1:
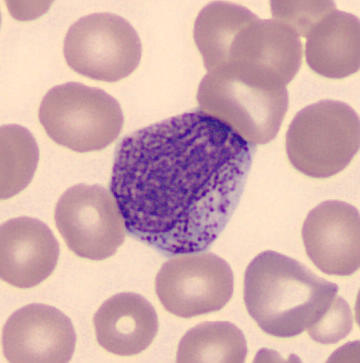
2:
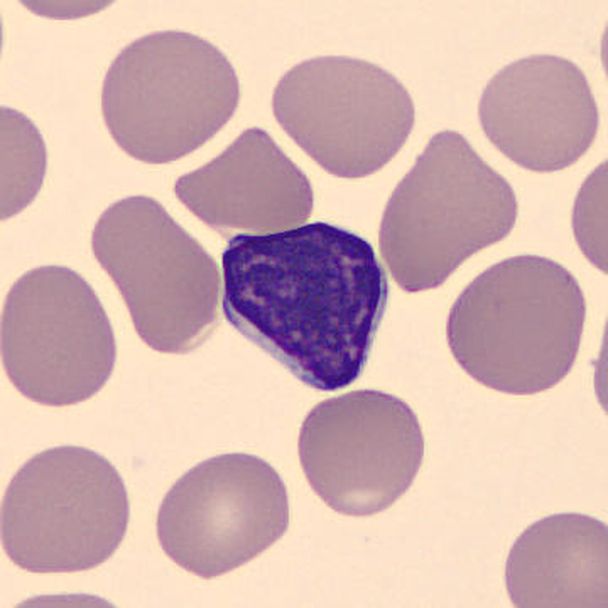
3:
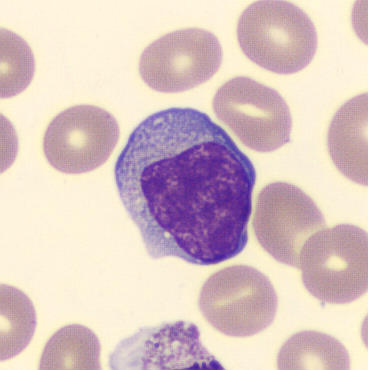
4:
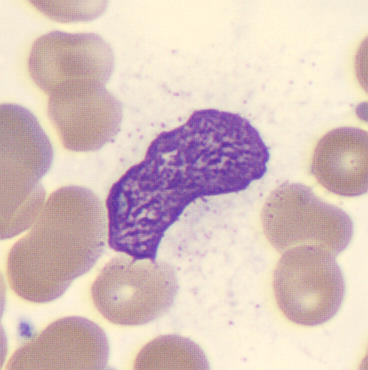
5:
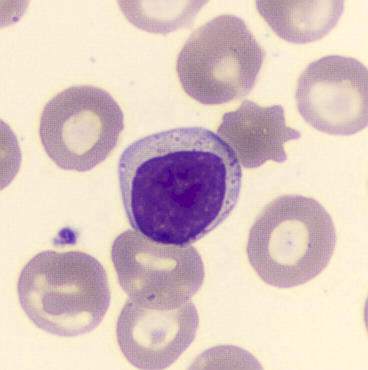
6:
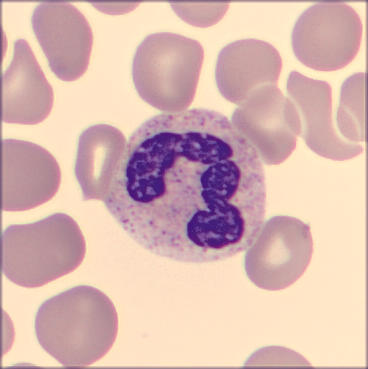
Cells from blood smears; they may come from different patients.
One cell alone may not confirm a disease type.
1: promyelocyte
2: chronic lymphocytic leukemia cell
3: hyperbasophilic/activated lymphocyte
4: lysed cell
5: lymphocyte
6: neutrophil